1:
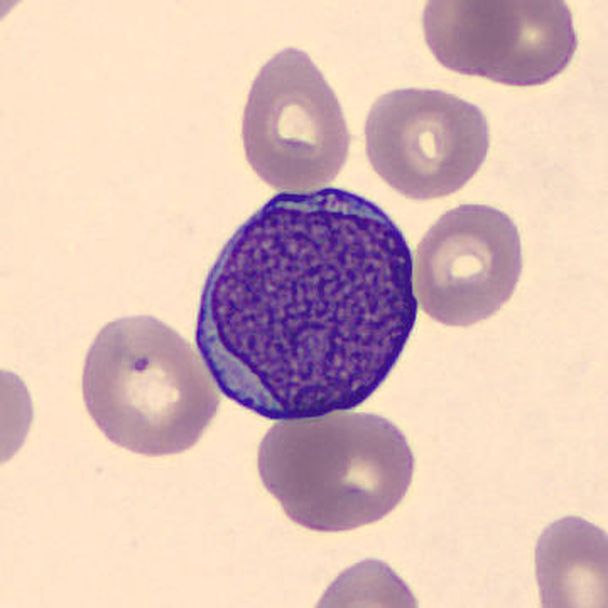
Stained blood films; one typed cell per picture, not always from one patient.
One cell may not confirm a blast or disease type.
Myeloblast.
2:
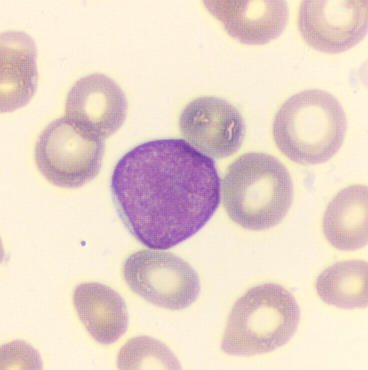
Lymphoblast.